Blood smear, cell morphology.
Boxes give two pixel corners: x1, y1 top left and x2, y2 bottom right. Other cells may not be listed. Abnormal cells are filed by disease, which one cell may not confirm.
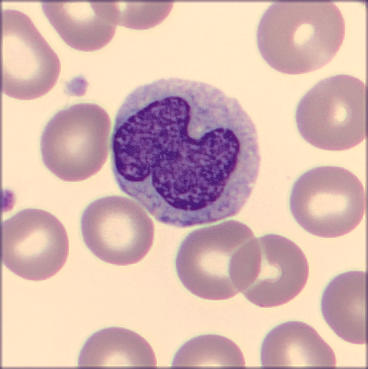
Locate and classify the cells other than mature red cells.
Monocyte: x1=108 y1=77 x2=260 y2=230